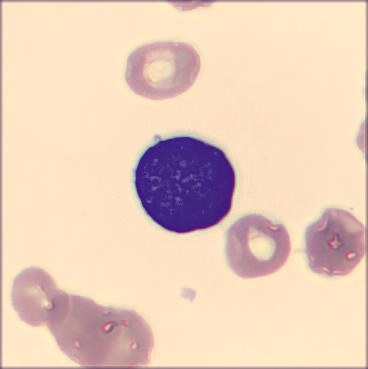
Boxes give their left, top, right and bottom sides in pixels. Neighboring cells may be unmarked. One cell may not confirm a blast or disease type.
Peripheral blood smear.
left=131, top=132, right=238, bottom=235: lymphoblast